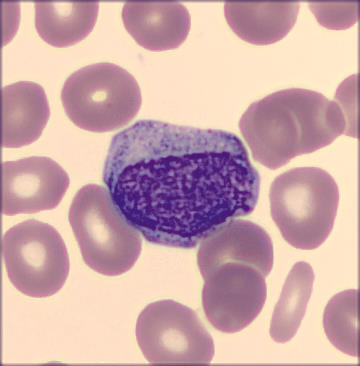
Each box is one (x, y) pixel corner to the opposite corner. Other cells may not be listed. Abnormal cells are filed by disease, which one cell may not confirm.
Stained blood film.
(101, 114) to (256, 250): myelocyte